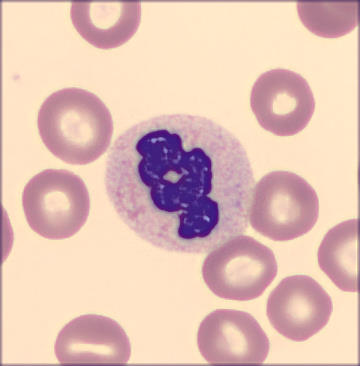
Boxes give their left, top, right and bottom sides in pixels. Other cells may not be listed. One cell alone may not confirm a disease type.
Blood smear, cell morphology.
left=102, top=112, right=252, bottom=257: neutrophil